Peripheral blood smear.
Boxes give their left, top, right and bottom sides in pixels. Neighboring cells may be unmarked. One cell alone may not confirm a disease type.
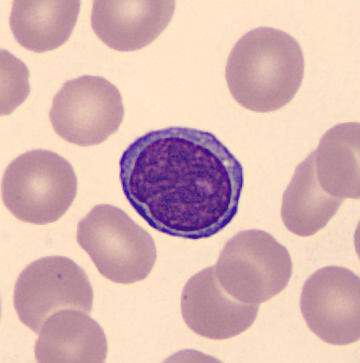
left=118, top=123, right=245, bottom=240: follicular lymphoma cell